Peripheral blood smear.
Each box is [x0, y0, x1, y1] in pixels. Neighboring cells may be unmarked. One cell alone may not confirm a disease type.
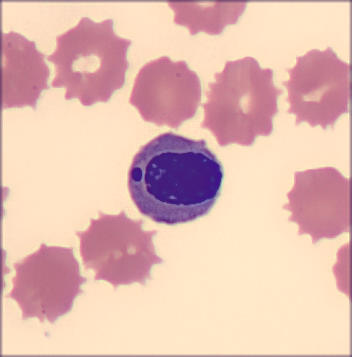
Erythroblast: [126, 130, 224, 226]